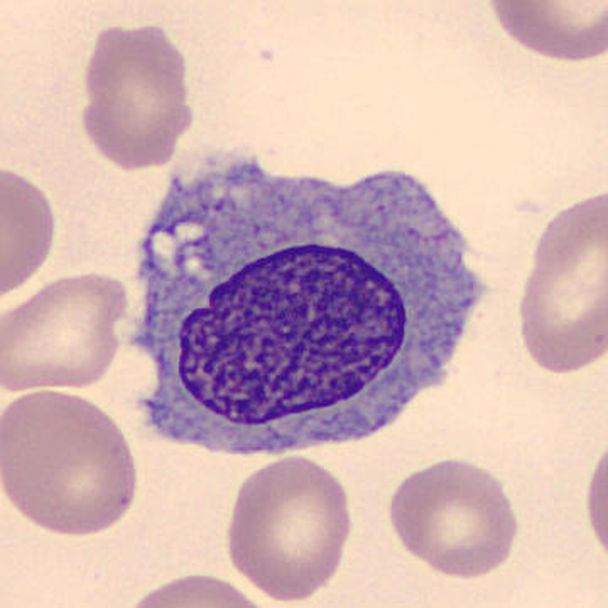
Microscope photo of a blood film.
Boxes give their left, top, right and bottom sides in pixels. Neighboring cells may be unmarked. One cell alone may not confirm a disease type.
left=134, top=151, right=476, bottom=460: monoblast